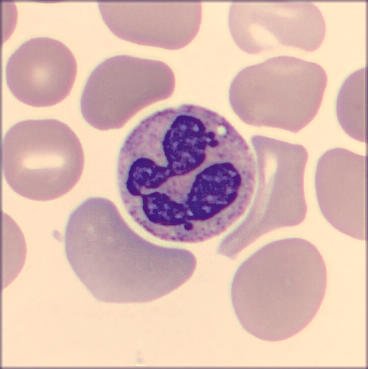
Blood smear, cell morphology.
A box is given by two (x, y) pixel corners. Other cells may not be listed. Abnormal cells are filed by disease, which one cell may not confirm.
Neutrophil: (114, 101)-(258, 247)